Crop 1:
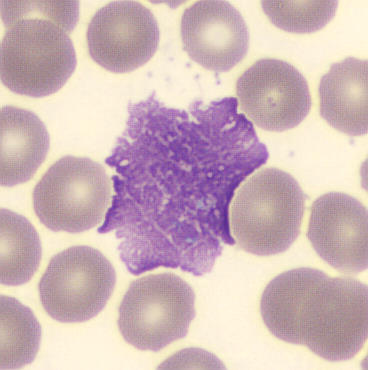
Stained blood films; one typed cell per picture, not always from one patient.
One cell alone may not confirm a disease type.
Lysed cell.
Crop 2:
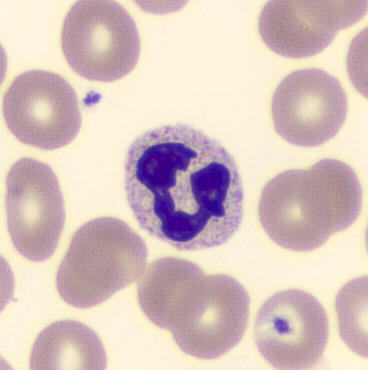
Neutrophil.
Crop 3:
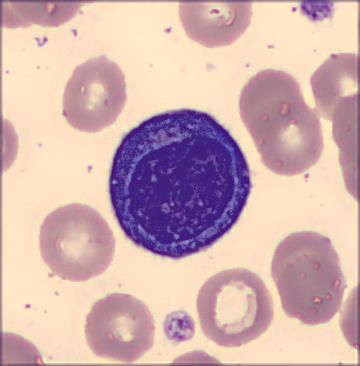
Hyperbasophilic/activated lymphocyte.